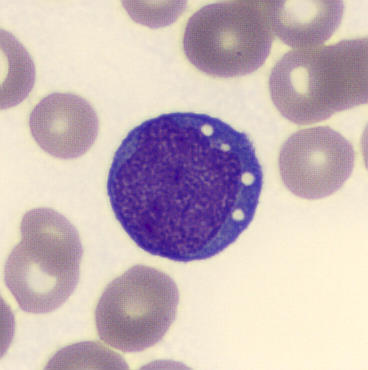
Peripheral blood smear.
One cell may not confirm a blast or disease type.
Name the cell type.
The cell is an undifferentiated blast.